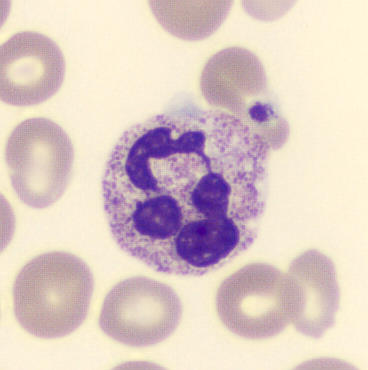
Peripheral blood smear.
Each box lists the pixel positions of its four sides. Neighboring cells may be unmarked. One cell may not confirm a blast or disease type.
Neutrophil: left=97, top=100, right=269, bottom=279